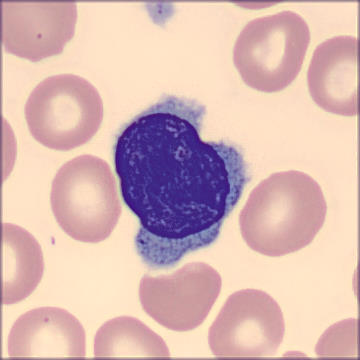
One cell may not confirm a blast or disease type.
Microscope photo of a blood film.
Lymphocyte.